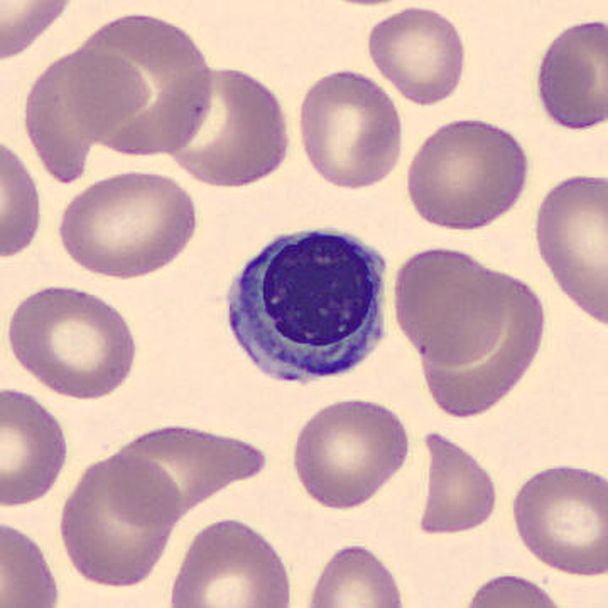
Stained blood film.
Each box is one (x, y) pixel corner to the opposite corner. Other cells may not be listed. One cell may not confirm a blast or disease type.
Erythroblast: (227, 223) to (389, 382)